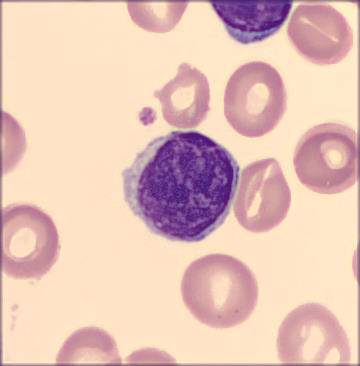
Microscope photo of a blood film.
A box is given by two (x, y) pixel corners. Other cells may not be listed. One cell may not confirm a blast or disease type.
Chronic lymphocytic leukemia cell: (123, 129)-(239, 244)